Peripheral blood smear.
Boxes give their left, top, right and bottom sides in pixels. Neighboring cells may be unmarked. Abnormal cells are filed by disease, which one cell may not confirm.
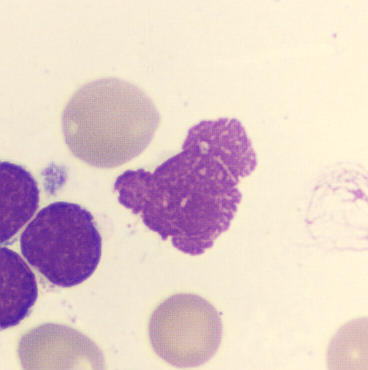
Lysed cell: left=113, top=117, right=258, bottom=259